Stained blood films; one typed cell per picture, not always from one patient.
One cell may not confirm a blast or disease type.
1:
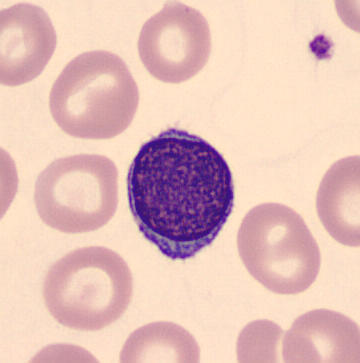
Marginal zone lymphoma cell.
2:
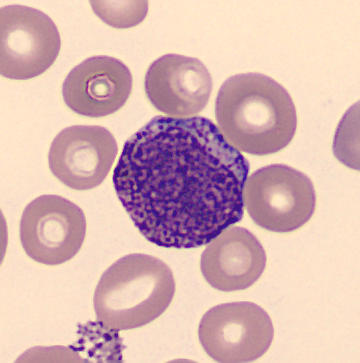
Large granular lymphocyte.
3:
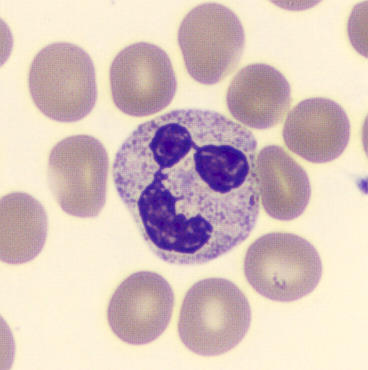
Neutrophil.
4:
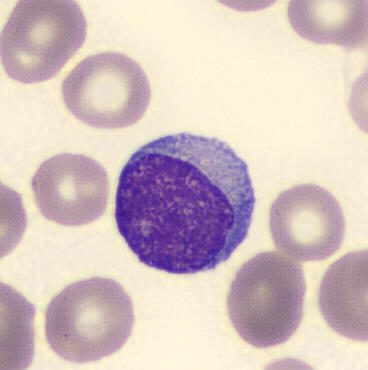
Undifferentiated blast.
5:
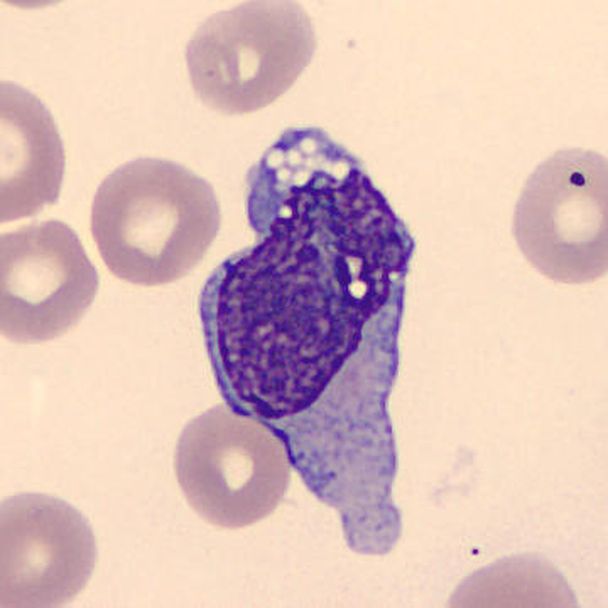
Monocyte.
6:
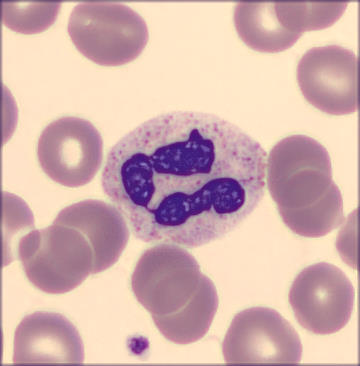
Neutrophil.